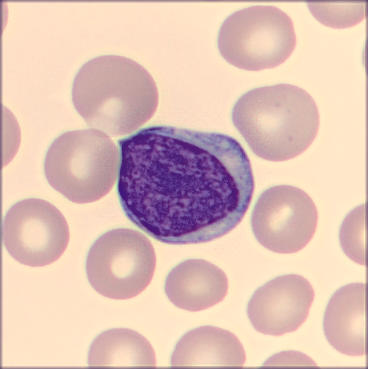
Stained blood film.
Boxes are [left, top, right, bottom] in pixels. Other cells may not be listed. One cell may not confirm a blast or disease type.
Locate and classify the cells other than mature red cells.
Chronic lymphocytic leukemia cell: [114, 121, 255, 247]